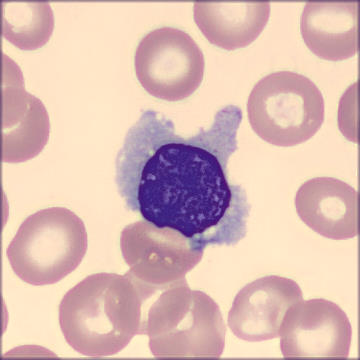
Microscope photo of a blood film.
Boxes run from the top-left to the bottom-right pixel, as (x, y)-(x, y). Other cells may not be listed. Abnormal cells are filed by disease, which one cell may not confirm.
Large granular lymphocyte: (114, 107)-(248, 275)